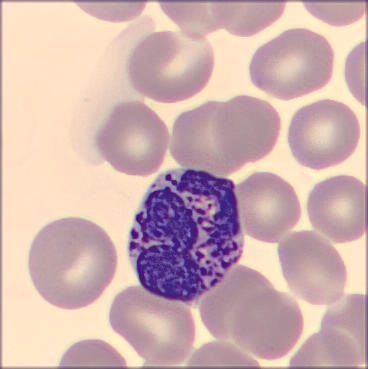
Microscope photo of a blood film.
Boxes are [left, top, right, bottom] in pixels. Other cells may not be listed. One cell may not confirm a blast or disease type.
Basophil: [126, 166, 243, 305]